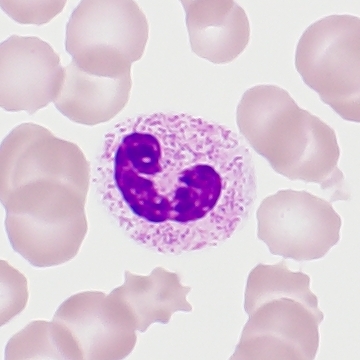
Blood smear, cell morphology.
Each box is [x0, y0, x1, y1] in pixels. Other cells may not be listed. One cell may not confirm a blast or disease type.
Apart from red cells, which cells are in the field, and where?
Neutrophil: [90, 106, 258, 257]